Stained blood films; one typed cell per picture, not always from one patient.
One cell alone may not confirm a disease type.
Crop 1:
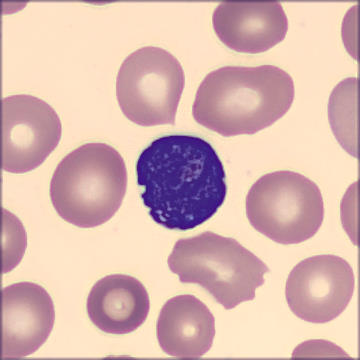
Lymphoblast.
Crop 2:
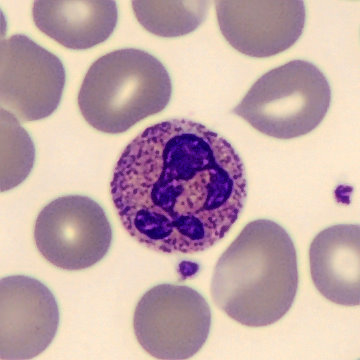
Neutrophil.
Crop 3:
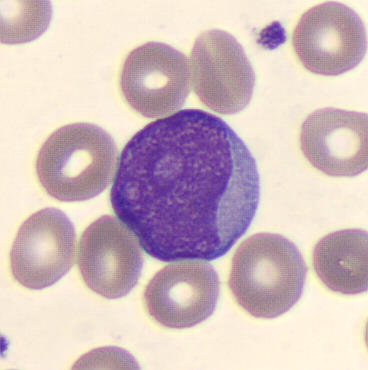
Myeloblast.
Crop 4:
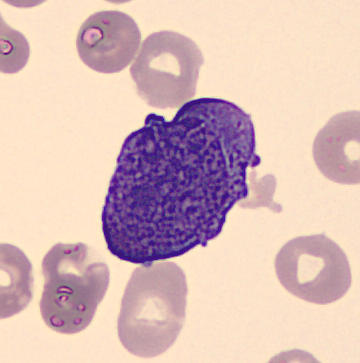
Acute promyelocytic leukemia (AML-M3) cell.